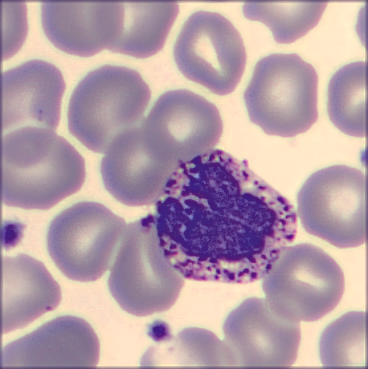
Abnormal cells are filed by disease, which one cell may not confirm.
Peripheral blood smear.
Classified as a basophil.